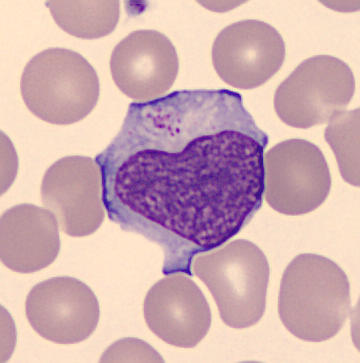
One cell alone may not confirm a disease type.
Peripheral blood smear.
Cell type: hyperbasophilic/activated lymphocyte.